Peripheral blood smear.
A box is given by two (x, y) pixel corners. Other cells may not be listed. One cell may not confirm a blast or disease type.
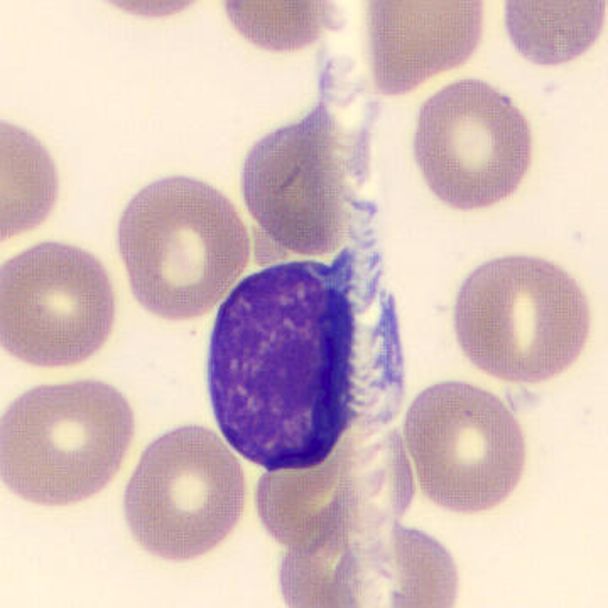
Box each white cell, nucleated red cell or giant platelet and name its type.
Undifferentiated blast: (203, 253)-(404, 473)